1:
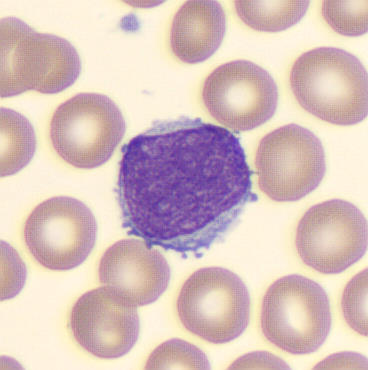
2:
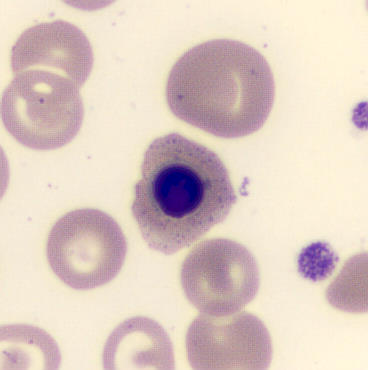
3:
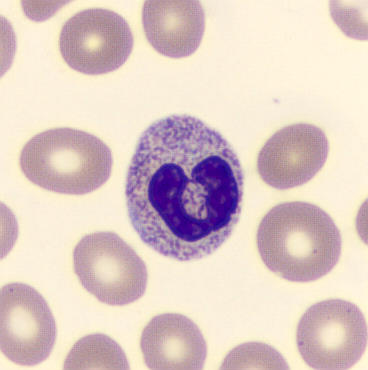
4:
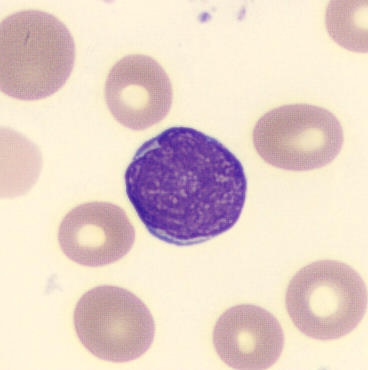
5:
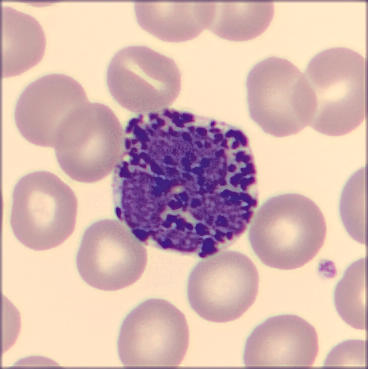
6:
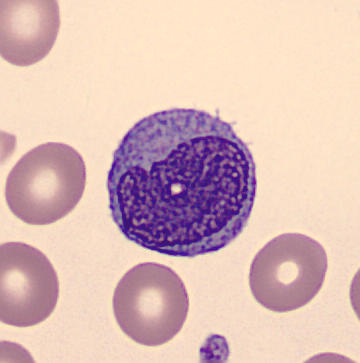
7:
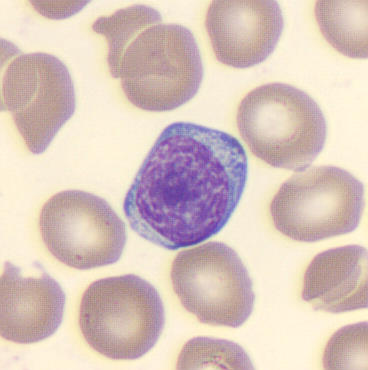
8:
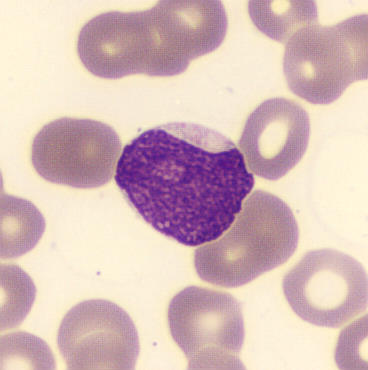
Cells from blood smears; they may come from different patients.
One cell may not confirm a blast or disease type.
1: mantle cell lymphoma cell
2: erythroblast
3: neutrophil
4: mantle cell lymphoma cell
5: basophil
6: monoblast
7: chronic lymphocytic leukemia cell
8: myeloblast